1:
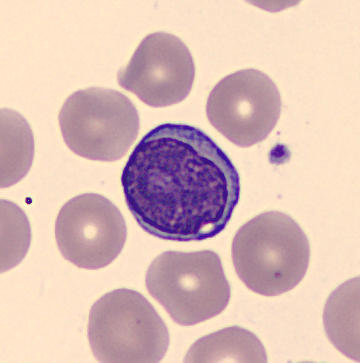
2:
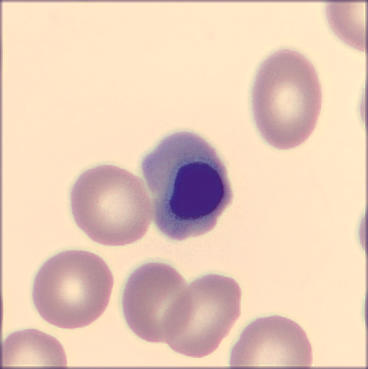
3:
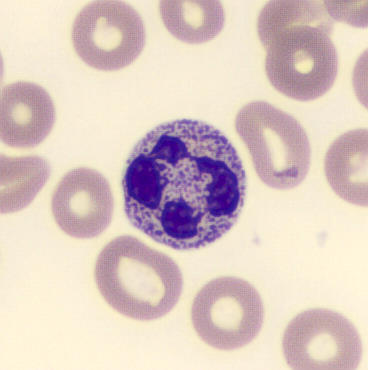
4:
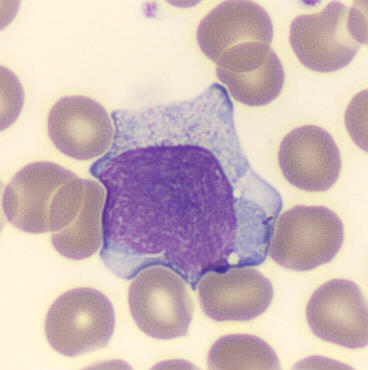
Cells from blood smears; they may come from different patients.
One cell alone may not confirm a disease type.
1: chronic lymphocytic leukemia cell
2: erythroblast
3: neutrophil
4: hyperbasophilic/activated lymphocyte